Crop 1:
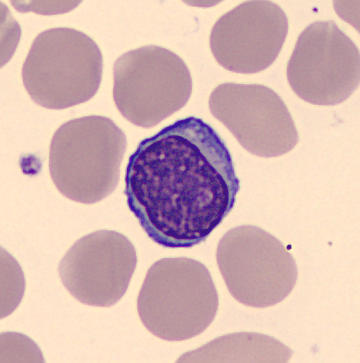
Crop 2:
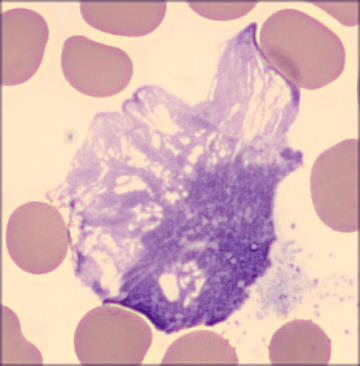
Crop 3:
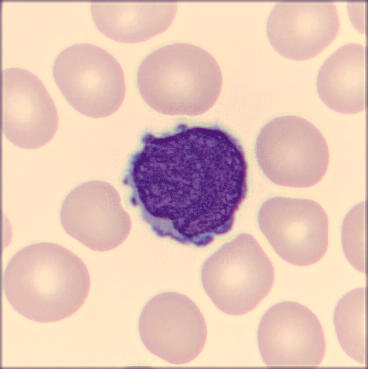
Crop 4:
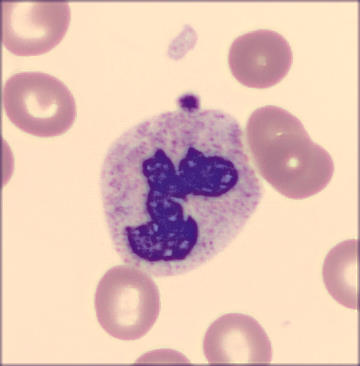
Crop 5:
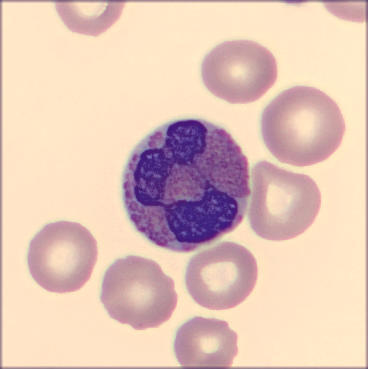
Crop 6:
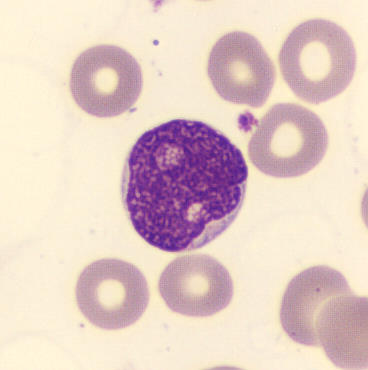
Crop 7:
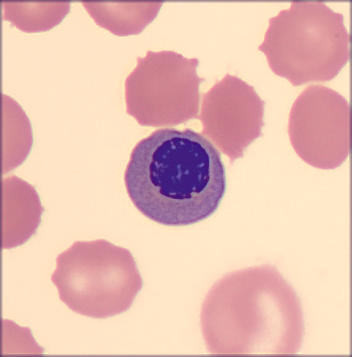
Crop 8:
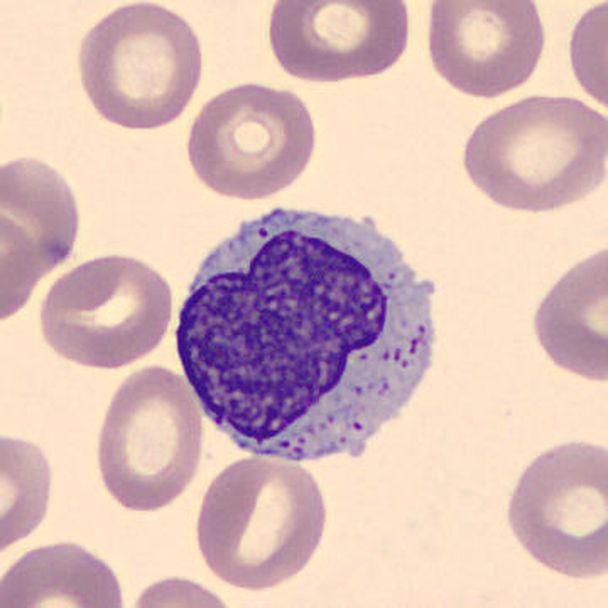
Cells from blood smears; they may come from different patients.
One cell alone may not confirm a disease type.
Crop 1: chronic lymphocytic leukemia cell
Crop 2: lysed cell
Crop 3: Sézary cell
Crop 4: neutrophil
Crop 5: eosinophil
Crop 6: myeloblast
Crop 7: erythroblast
Crop 8: large granular lymphocyte